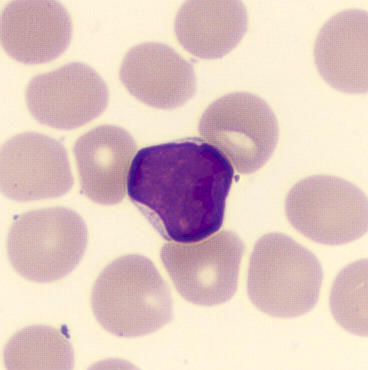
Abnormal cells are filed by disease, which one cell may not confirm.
Microscope photo of a blood film.
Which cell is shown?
Follicular lymphoma cell.